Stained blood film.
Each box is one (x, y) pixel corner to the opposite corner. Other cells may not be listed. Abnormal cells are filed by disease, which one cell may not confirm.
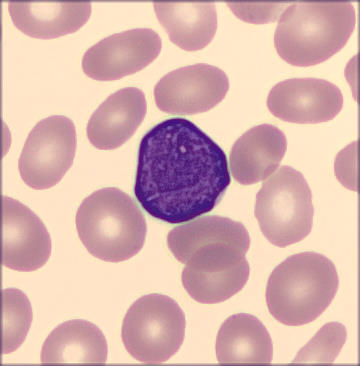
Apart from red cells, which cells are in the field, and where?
Lymphoblast: (131, 116) to (230, 224)